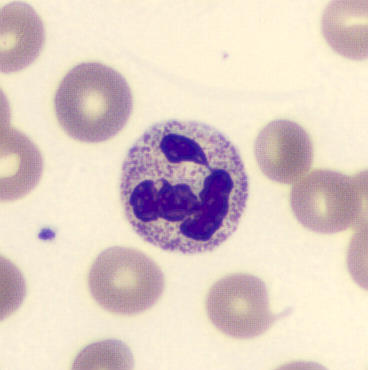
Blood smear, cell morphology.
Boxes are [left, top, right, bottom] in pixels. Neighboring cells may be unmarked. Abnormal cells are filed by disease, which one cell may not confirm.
Neutrophil: [118, 117, 252, 258]